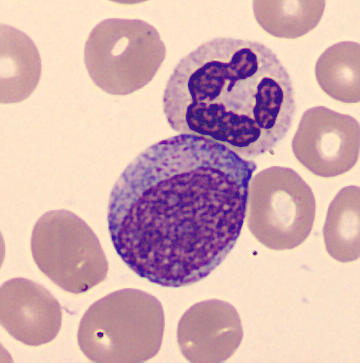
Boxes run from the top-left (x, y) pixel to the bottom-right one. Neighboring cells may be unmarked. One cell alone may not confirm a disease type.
Stained blood film.
(103, 134) to (252, 289): myelocyte
(161, 33) to (293, 160): neutrophil